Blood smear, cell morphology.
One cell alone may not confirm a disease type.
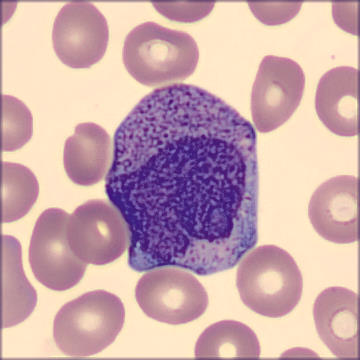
The cell is an acute promyelocytic leukemia (AML-M3) cell.